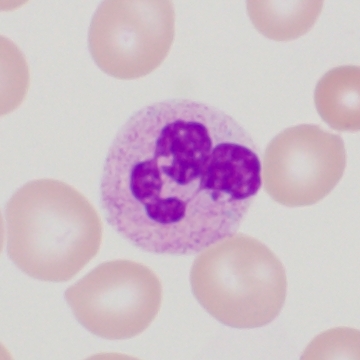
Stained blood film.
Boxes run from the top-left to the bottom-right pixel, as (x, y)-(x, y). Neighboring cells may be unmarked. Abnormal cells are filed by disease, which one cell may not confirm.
Neutrophil: (95, 94)-(266, 258)